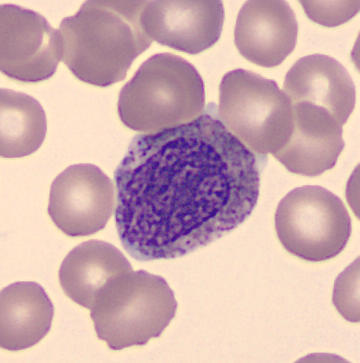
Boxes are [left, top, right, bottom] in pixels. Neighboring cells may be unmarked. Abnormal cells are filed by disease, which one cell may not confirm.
Stained blood film.
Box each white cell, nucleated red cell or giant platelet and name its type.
Myelocyte: [112, 111, 260, 262]